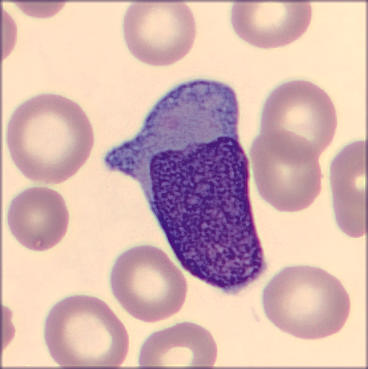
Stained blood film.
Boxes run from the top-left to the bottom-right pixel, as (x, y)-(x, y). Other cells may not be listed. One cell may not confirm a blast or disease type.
(100, 77)-(263, 296): myeloblast